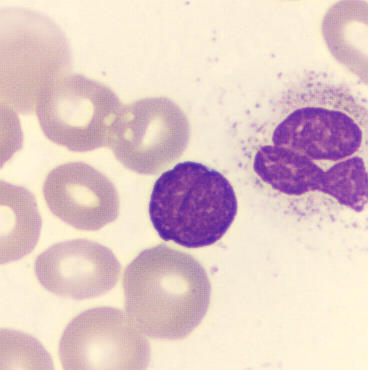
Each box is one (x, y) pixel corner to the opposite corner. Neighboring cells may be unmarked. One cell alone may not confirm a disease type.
Stained blood film.
(145, 159) to (239, 248): follicular lymphoma cell
(237, 74) to (363, 212): lysed cell